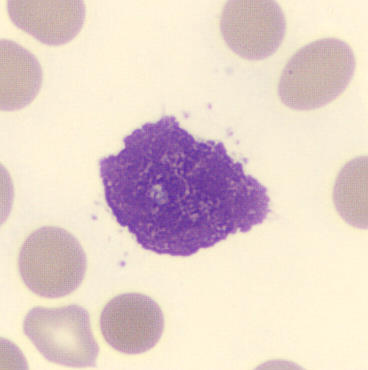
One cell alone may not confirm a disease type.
Blood smear, cell morphology.
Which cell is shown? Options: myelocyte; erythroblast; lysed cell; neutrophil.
The cell is a lysed cell.